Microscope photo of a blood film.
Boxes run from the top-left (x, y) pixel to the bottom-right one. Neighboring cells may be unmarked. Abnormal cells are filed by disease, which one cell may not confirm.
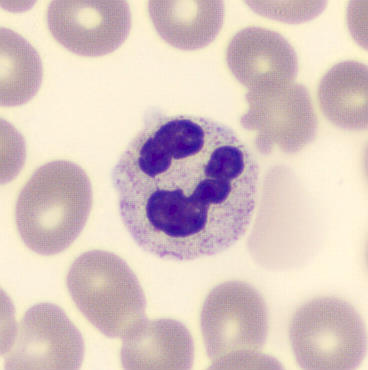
Neutrophil: (112, 112) to (260, 263)